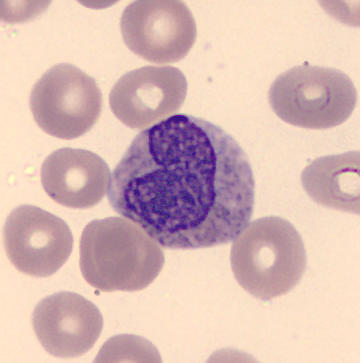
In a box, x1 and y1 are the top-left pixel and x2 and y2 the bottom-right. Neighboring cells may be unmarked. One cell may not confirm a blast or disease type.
Peripheral blood smear.
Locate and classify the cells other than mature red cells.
Metamyelocyte: x1=107 y1=112 x2=256 y2=252